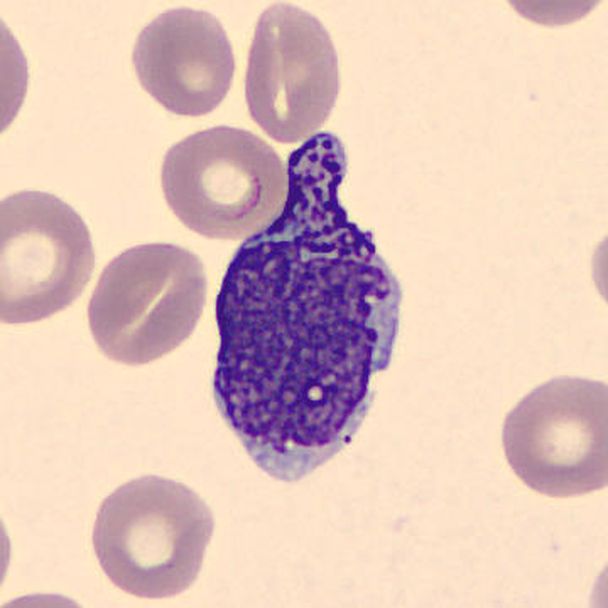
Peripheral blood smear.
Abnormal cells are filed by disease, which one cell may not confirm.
The cell is a myeloblast.